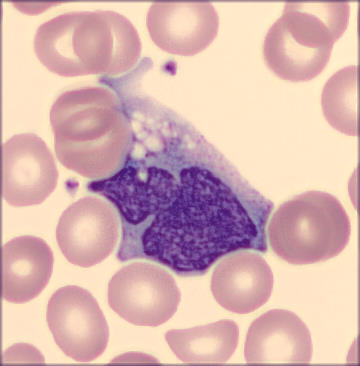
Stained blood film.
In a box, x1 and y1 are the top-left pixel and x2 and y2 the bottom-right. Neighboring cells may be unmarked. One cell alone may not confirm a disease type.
x1=88 y1=102 x2=272 y2=277: monocyte